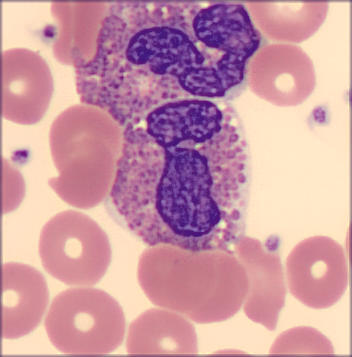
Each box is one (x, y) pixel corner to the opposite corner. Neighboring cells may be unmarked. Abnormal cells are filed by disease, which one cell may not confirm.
Blood smear, cell morphology.
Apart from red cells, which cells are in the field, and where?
Eosinophil: (75, 3) to (258, 140)
Eosinophil: (111, 96) to (252, 252)